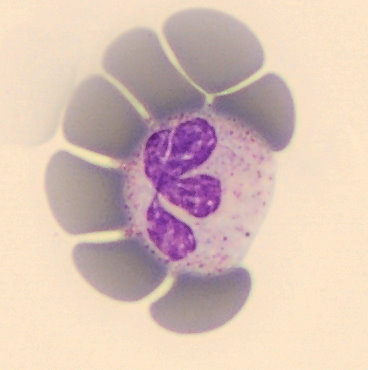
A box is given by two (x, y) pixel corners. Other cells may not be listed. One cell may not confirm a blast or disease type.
Stained blood film.
Neutrophil: (123, 109)-(279, 276)